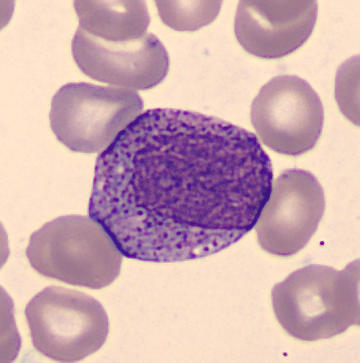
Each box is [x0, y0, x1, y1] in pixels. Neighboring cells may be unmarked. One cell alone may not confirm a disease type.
Blood smear, cell morphology.
[86, 104, 273, 265]: promyelocyte